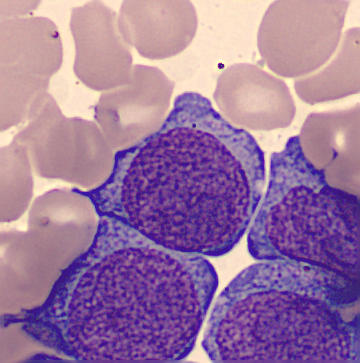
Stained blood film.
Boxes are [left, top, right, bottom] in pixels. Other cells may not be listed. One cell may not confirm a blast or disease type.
[14, 233, 218, 362]: monoblast
[102, 95, 262, 257]: monoblast